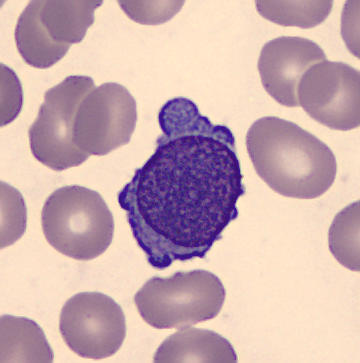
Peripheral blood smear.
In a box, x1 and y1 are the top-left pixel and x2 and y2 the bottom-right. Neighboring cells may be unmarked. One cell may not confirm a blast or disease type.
Undifferentiated blast: x1=117 y1=100 x2=246 y2=270